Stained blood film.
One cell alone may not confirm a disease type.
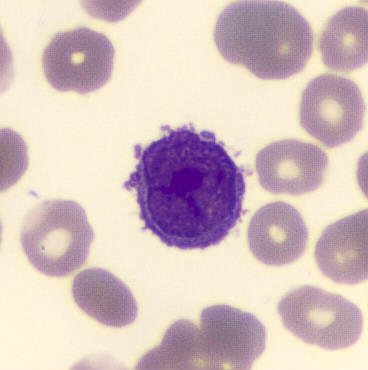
Cell type: acute promyelocytic leukemia (AML-M3) cell.